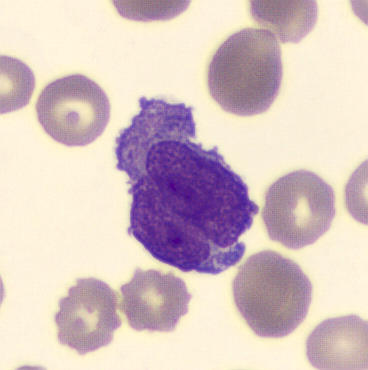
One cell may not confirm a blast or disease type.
Blood smear, cell morphology.
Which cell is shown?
This is an acute promyelocytic leukemia (AML-M3) cell.